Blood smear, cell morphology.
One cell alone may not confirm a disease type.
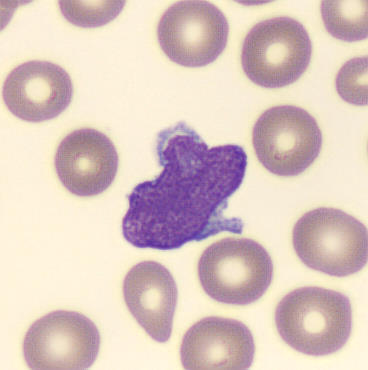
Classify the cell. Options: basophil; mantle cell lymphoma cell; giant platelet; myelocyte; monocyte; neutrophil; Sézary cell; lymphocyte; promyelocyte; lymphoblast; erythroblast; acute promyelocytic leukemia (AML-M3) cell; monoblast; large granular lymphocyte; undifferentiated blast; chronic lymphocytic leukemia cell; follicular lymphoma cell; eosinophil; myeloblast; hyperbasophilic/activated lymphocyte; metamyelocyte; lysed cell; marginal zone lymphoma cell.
The cell is an undifferentiated blast.